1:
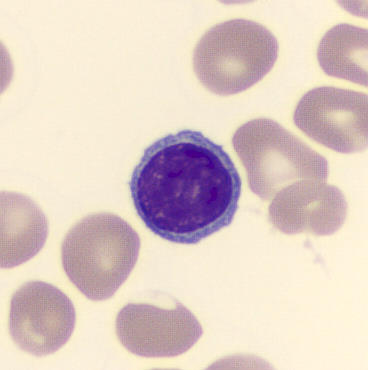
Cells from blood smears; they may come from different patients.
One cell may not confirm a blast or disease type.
Marginal zone lymphoma cell.
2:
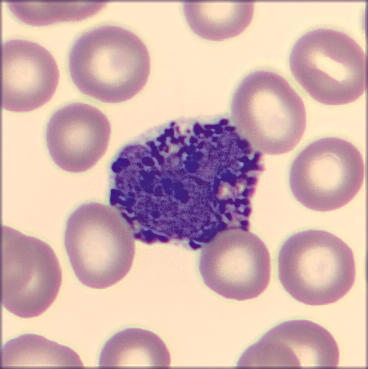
Basophil.